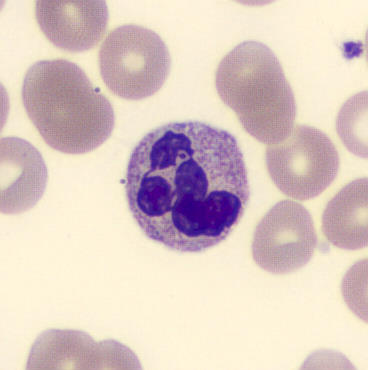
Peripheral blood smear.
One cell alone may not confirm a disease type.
The cell is a neutrophil.